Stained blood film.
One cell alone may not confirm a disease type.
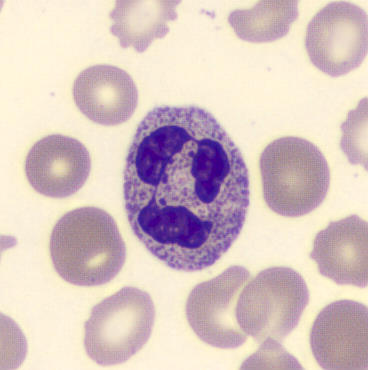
Classified as a neutrophil.